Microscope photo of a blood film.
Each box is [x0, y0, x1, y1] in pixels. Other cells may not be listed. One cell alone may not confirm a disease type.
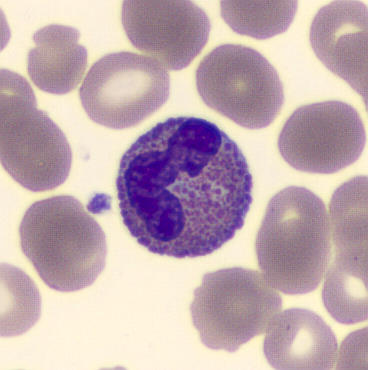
[114, 114, 256, 262]: eosinophil